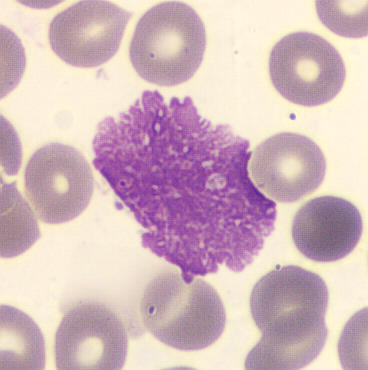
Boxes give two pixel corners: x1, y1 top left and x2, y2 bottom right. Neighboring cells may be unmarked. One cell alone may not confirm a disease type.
Stained blood film.
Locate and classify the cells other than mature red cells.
Lysed cell: x1=90 y1=85 x2=275 y2=282